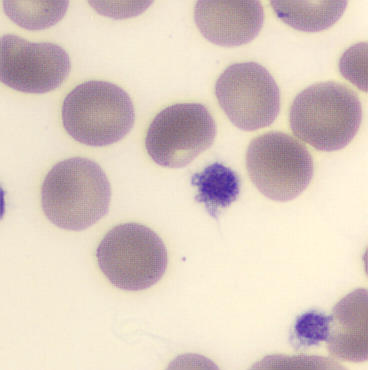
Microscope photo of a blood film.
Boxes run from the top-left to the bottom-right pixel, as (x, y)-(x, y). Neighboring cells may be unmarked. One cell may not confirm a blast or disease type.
(187, 152)-(245, 222): giant platelet